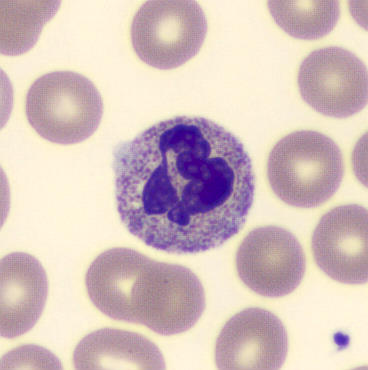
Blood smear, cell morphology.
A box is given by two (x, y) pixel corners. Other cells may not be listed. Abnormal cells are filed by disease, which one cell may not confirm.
Neutrophil: (111, 111)-(258, 256)